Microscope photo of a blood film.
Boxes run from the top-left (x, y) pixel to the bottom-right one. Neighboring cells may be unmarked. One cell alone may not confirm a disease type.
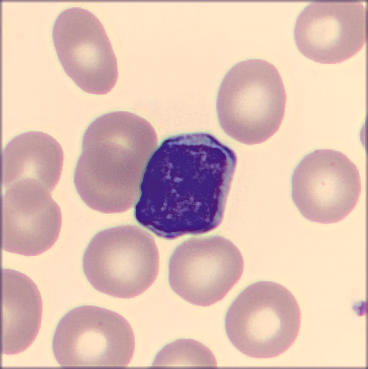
Chronic lymphocytic leukemia cell: (133, 128) to (237, 239)